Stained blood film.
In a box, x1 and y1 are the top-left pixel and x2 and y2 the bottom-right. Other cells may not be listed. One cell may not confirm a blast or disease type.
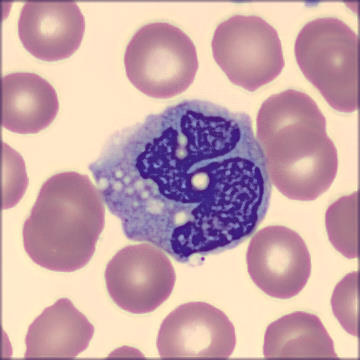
Monocyte: x1=89 y1=96 x2=275 y2=268